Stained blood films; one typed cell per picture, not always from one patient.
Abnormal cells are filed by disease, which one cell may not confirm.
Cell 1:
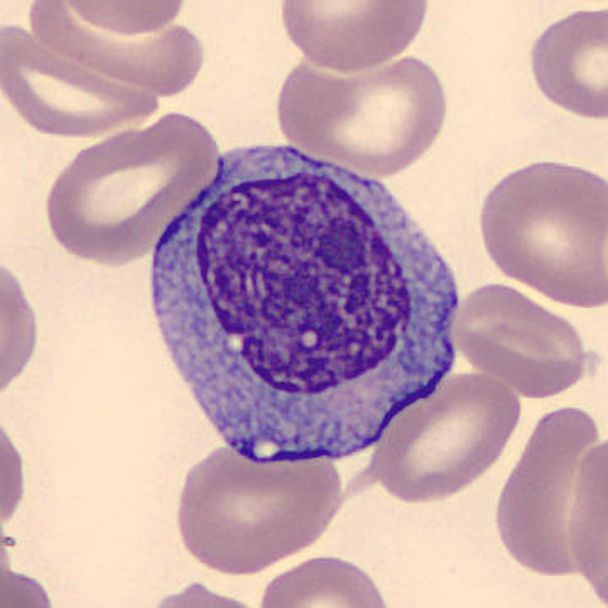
Monoblast.
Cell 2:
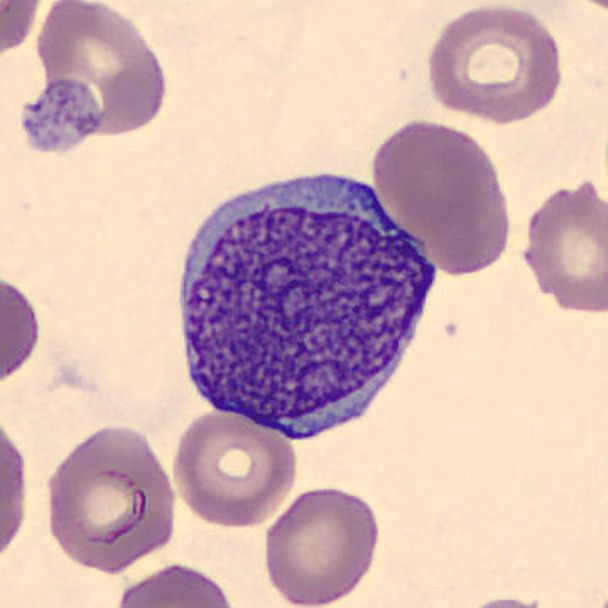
Myeloblast.